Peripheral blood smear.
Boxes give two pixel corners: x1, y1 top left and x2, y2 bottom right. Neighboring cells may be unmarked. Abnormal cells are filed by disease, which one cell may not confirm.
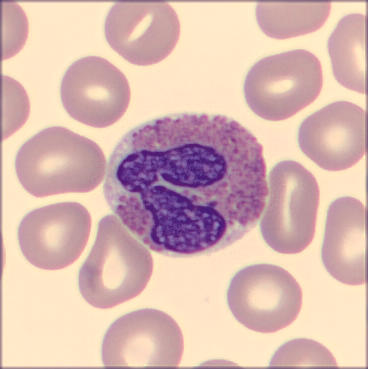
Eosinophil: x1=104 y1=107 x2=269 y2=257